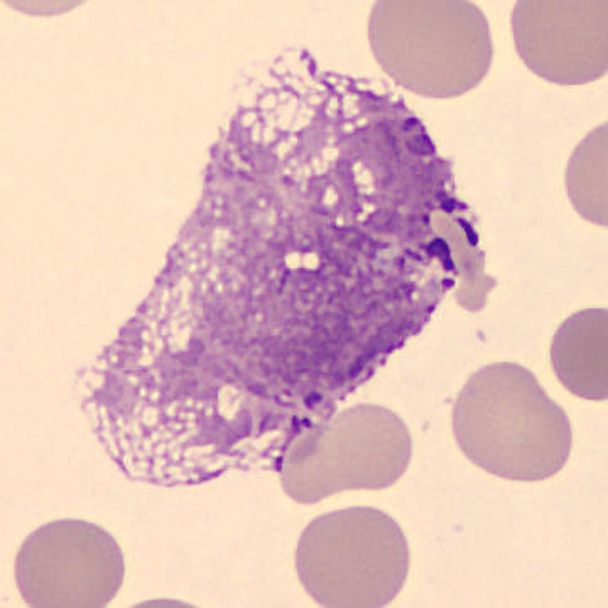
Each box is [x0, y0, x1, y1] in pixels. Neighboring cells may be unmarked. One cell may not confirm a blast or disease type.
Stained blood film.
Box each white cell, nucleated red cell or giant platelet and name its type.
Lysed cell: [86, 40, 494, 489]